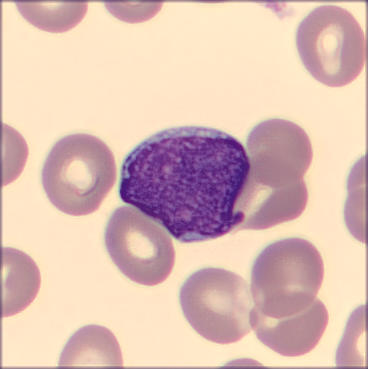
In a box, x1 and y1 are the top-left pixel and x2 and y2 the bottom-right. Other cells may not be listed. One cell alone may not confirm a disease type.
Peripheral blood smear.
Lymphoblast: x1=119 y1=123 x2=250 y2=244